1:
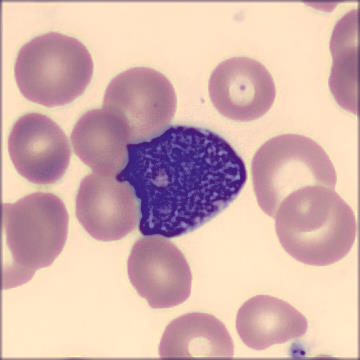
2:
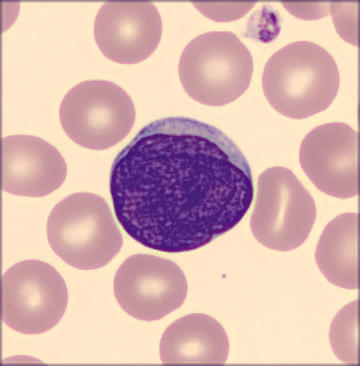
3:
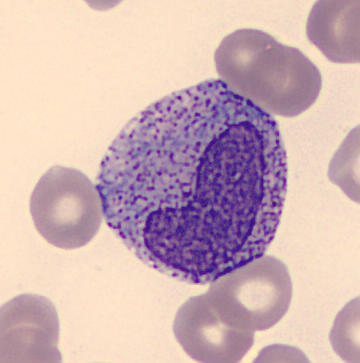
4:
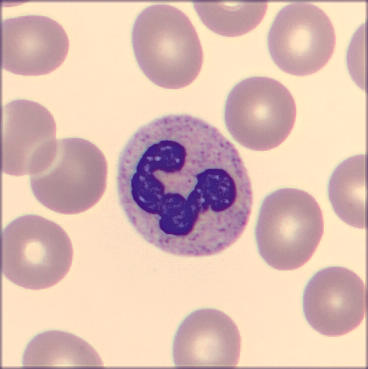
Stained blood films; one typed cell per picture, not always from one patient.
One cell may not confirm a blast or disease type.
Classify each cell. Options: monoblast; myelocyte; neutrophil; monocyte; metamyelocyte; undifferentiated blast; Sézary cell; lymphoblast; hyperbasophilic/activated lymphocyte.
1: lymphoblast
2: Sézary cell
3: metamyelocyte
4: neutrophil